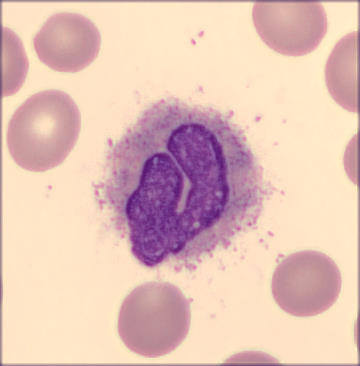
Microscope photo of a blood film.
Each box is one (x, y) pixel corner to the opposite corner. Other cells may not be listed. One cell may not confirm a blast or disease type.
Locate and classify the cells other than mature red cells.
Lysed cell: (100, 98) to (264, 272)